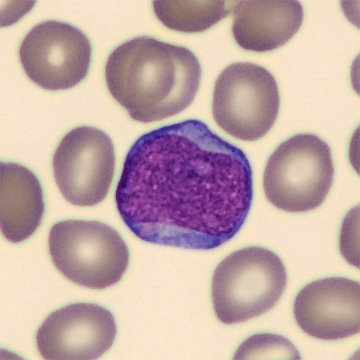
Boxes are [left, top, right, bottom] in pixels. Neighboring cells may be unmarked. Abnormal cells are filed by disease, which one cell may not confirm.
Microscope photo of a blood film.
Undifferentiated blast: [113, 116, 257, 253]